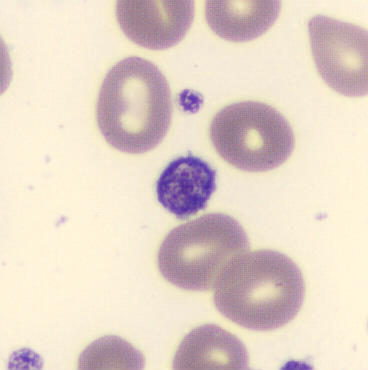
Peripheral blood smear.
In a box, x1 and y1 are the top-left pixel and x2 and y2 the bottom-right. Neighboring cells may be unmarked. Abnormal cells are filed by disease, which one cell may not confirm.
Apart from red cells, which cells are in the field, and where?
Giant platelet: x1=137 y1=145 x2=227 y2=220